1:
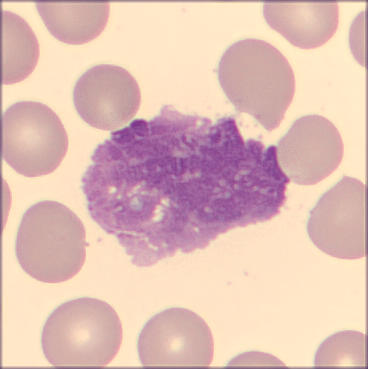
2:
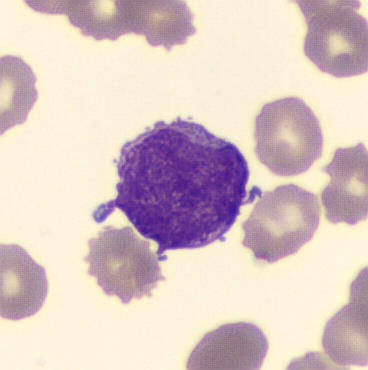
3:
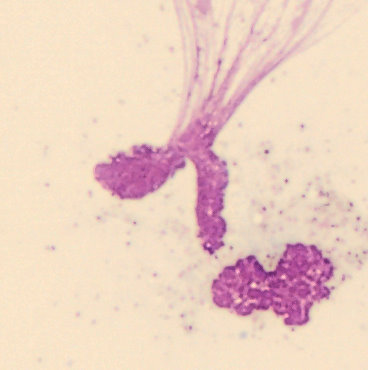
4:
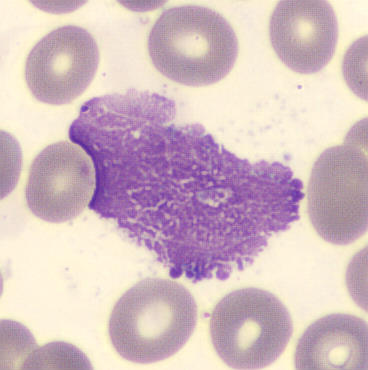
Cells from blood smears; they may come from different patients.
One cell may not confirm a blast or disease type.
1: lysed cell
2: acute promyelocytic leukemia (AML-M3) cell
3: lysed cell
4: lysed cell